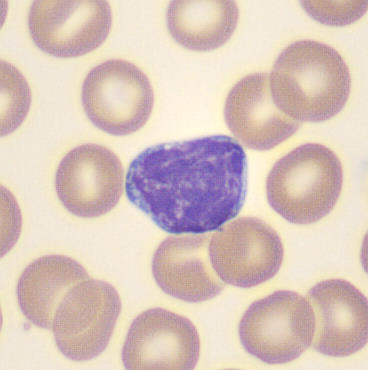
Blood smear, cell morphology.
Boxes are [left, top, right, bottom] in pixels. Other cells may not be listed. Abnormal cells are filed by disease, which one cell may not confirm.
Chronic lymphocytic leukemia cell: [122, 126, 253, 236]